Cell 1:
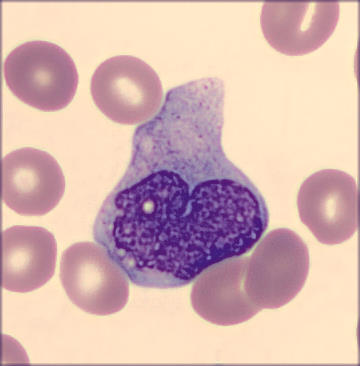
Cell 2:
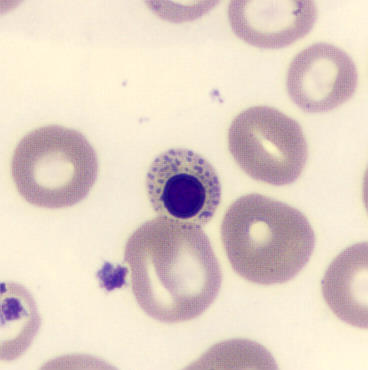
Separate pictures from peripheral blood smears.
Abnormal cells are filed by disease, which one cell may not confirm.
Cell 1: monocyte
Cell 2: erythroblast